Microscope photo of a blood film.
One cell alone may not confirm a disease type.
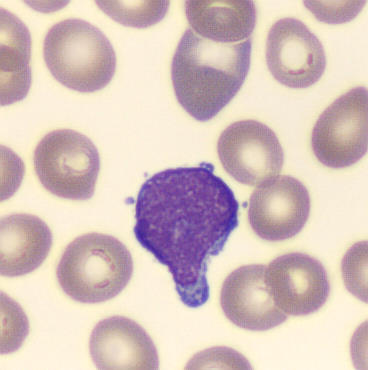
Lymphoblast.